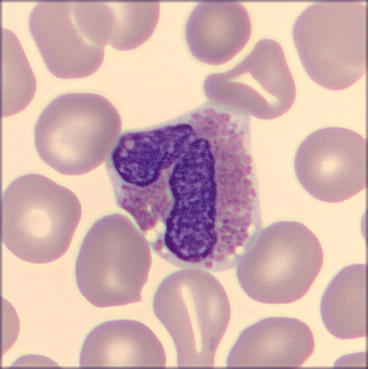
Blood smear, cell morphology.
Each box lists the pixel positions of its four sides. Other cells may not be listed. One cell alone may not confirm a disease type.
Eosinophil: left=105, top=105, right=260, bottom=273